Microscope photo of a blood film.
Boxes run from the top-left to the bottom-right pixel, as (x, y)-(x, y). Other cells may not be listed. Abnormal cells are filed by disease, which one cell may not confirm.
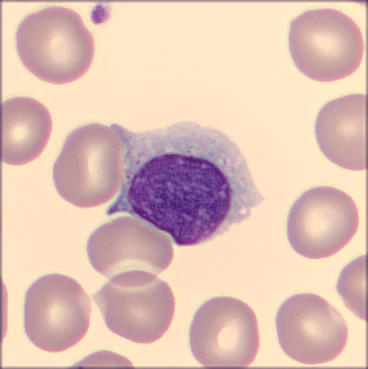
Large granular lymphocyte: (121, 119)-(260, 247)